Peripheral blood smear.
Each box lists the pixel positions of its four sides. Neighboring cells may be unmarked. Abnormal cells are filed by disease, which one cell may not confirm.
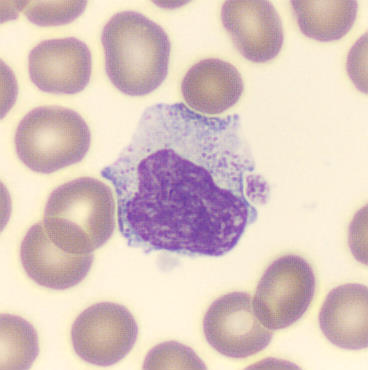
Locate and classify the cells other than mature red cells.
Large granular lymphocyte: left=100, top=99, right=262, bottom=267